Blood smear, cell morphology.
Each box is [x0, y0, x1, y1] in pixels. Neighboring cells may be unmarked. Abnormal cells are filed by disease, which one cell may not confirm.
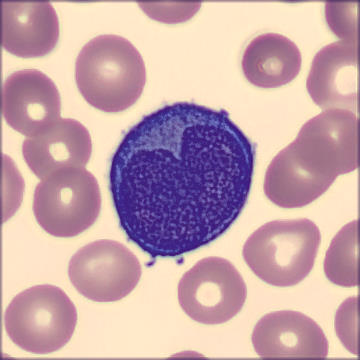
Acute promyelocytic leukemia (AML-M3) cell: [107, 99, 257, 261]